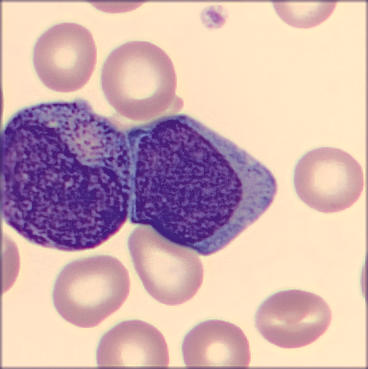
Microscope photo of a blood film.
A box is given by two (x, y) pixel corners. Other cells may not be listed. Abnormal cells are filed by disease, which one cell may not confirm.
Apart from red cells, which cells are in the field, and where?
Myeloblast: (1, 97)-(131, 254)
Myeloblast: (124, 110)-(275, 257)